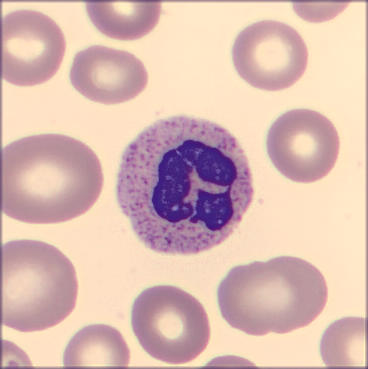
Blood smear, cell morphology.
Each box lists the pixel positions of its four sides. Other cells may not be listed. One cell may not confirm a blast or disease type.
Neutrophil: left=114, top=115, right=255, bottom=258